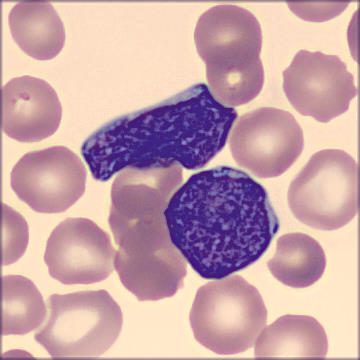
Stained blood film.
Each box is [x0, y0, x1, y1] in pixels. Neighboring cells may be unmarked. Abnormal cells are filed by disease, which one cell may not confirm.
Lymphoblast: [79, 81, 239, 184]
Lymphoblast: [165, 165, 276, 279]